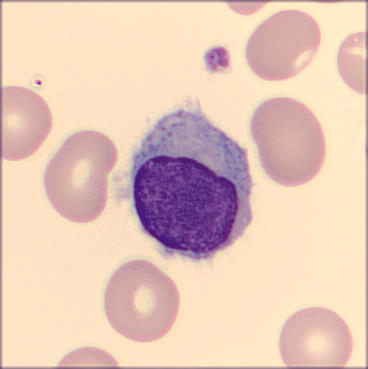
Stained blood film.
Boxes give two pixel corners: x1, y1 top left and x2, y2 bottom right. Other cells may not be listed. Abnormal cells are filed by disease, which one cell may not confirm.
x1=128 y1=107 x2=254 y2=262: marginal zone lymphoma cell